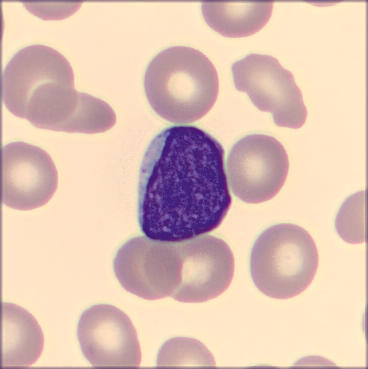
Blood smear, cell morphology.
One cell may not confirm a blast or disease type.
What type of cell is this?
Chronic lymphocytic leukemia cell.